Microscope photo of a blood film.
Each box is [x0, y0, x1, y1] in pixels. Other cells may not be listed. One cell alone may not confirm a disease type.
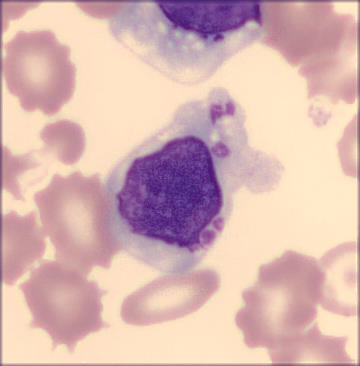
Large granular lymphocyte: [103, 96, 239, 277]
Large granular lymphocyte: [110, 0, 263, 83]